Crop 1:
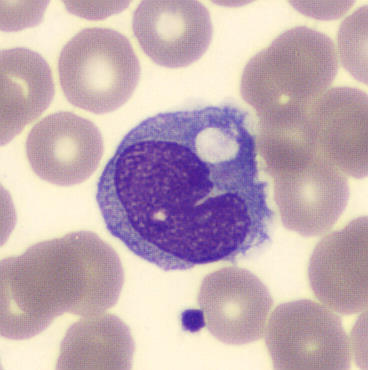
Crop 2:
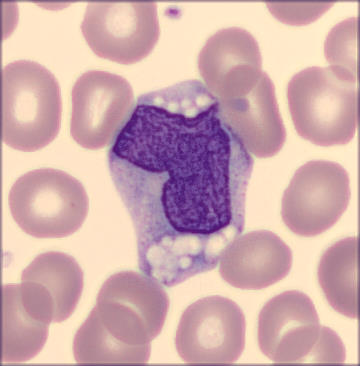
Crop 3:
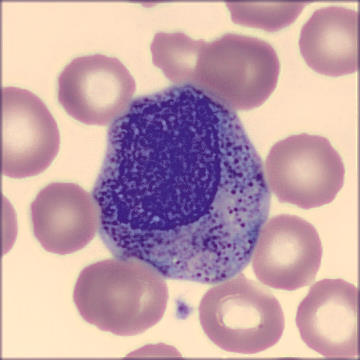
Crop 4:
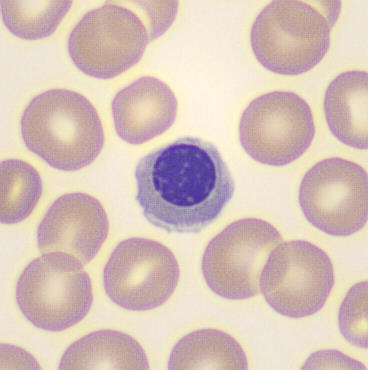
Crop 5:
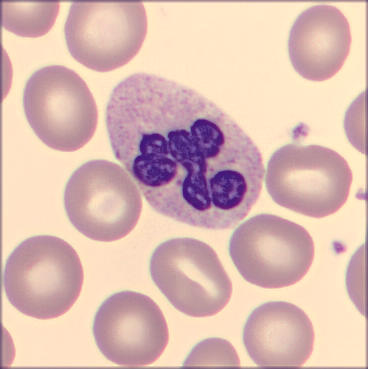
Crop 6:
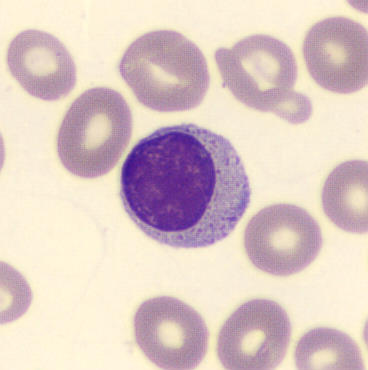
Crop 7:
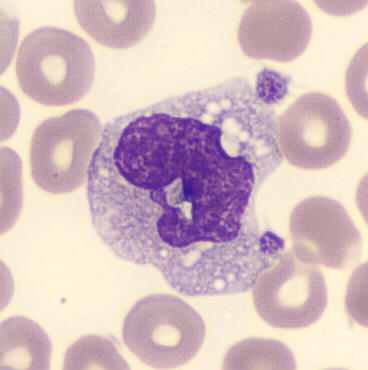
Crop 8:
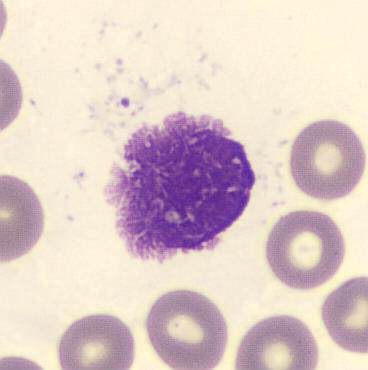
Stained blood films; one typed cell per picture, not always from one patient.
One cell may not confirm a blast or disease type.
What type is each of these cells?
Crop 1: monocyte
Crop 2: monocyte
Crop 3: promyelocyte
Crop 4: erythroblast
Crop 5: neutrophil
Crop 6: large granular lymphocyte
Crop 7: monocyte
Crop 8: lysed cell